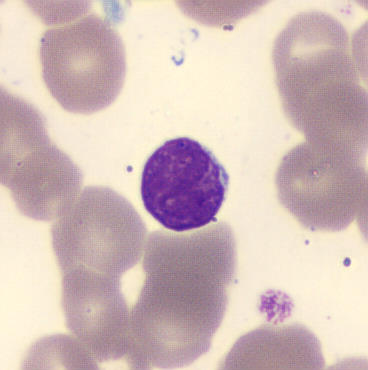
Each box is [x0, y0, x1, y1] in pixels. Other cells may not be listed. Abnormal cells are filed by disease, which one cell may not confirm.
Stained blood film.
Sézary cell: [139, 133, 231, 232]